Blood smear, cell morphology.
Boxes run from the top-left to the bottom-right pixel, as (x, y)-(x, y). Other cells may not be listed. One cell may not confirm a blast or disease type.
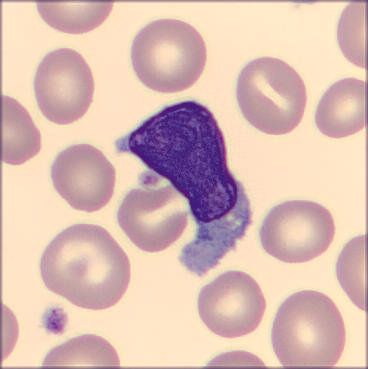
(114, 99)-(252, 275): Sézary cell